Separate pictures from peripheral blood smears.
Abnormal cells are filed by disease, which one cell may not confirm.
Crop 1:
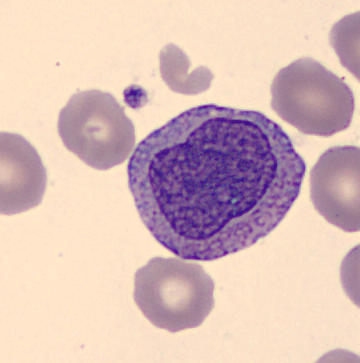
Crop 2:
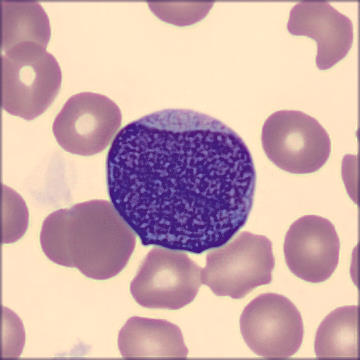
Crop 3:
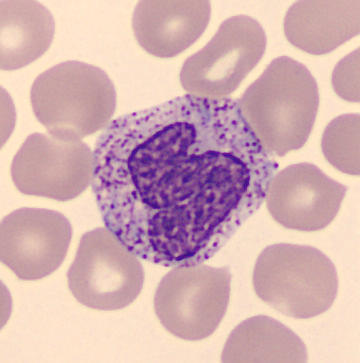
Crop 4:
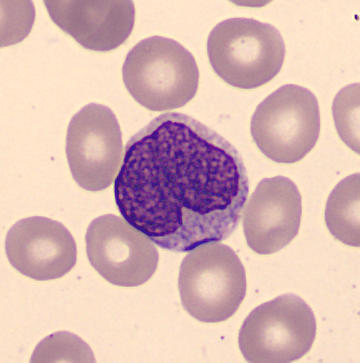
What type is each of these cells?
Crop 1: acute promyelocytic leukemia (AML-M3) cell
Crop 2: acute promyelocytic leukemia (AML-M3) cell
Crop 3: metamyelocyte
Crop 4: metamyelocyte